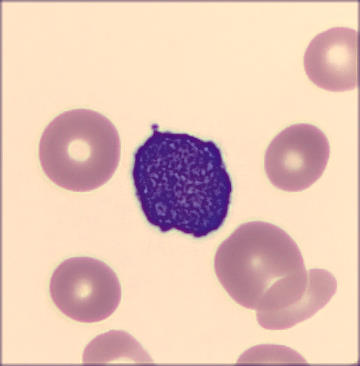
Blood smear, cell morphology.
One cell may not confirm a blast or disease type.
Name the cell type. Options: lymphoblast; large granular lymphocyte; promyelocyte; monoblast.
This is a lymphoblast.